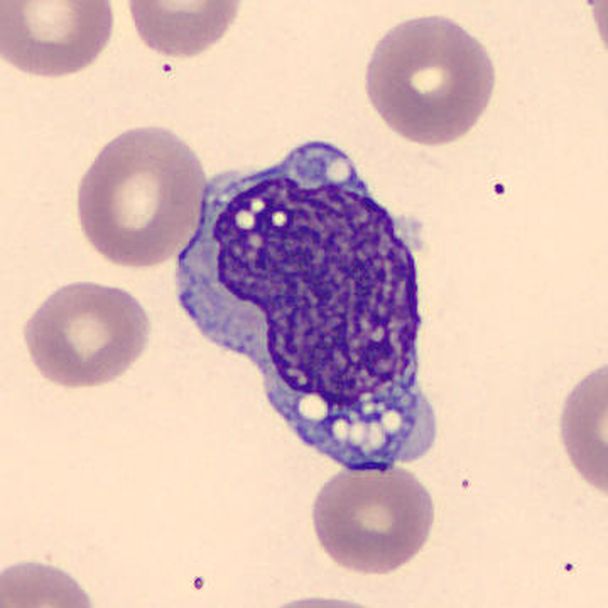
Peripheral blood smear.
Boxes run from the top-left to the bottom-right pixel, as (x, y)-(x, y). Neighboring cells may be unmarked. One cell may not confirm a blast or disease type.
Monocyte: (171, 135)-(428, 476)